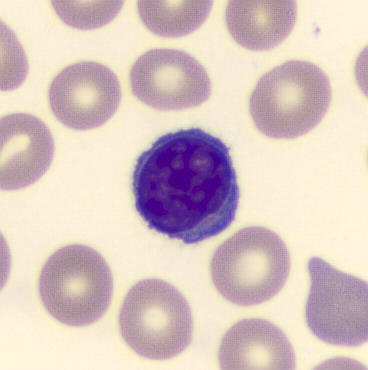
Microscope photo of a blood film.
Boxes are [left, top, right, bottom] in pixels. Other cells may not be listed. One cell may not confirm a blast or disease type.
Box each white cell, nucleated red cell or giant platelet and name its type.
Lymphocyte: [129, 124, 243, 246]